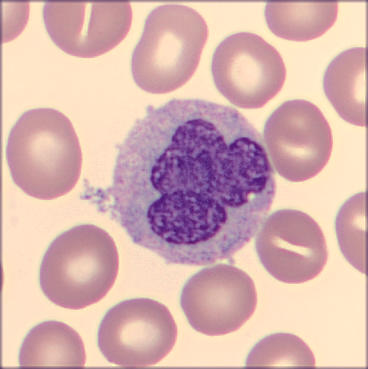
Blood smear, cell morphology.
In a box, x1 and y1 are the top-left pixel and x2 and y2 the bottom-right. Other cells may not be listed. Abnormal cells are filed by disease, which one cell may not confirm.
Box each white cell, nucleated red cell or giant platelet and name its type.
Monocyte: x1=109 y1=96 x2=277 y2=268